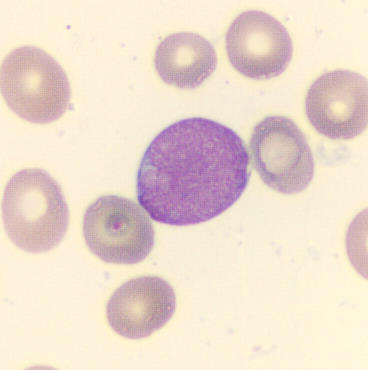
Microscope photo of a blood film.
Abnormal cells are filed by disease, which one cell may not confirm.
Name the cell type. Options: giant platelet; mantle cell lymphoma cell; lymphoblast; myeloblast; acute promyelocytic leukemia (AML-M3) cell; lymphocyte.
This is a lymphoblast.